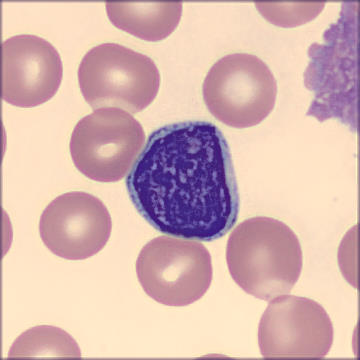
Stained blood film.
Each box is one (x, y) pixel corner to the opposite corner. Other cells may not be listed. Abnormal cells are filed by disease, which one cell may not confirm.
Chronic lymphocytic leukemia cell: (125, 118) to (240, 242)
Lysed cell: (304, 5) to (357, 134)